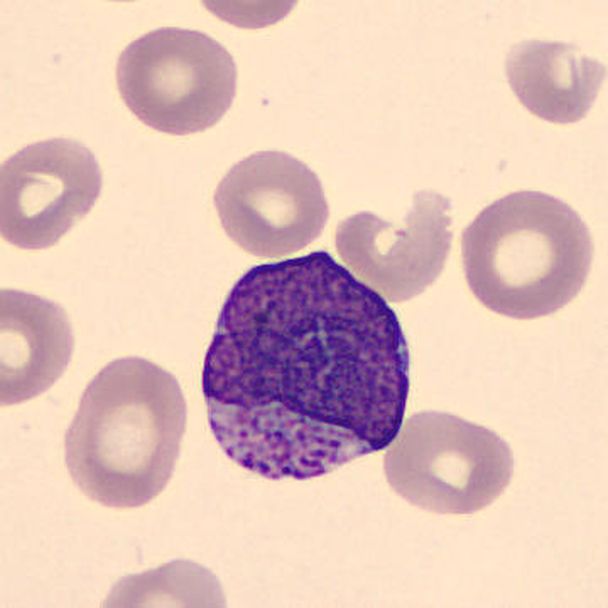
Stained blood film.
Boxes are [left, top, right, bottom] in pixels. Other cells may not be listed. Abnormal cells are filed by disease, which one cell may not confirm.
[199, 250, 415, 486]: myeloblast